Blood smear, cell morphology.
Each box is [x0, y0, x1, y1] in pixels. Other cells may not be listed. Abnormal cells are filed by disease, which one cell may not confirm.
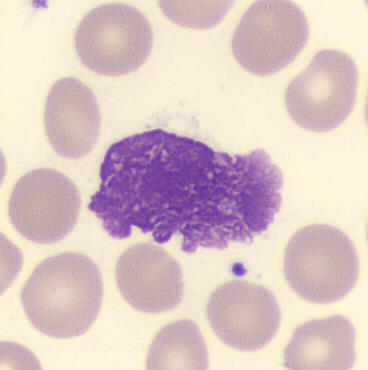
[86, 106, 281, 255]: lysed cell